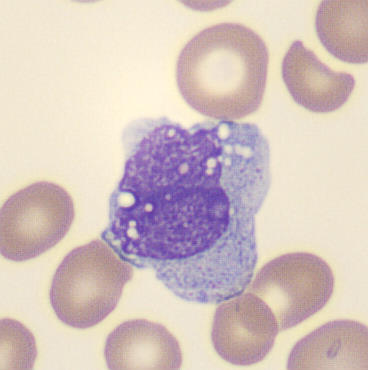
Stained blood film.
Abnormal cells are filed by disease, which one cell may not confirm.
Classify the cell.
Monocyte.